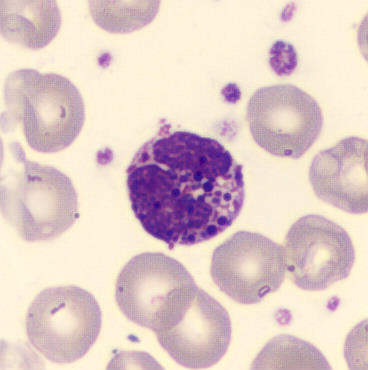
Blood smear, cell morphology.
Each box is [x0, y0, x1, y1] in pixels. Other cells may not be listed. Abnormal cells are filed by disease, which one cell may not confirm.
[124, 124, 247, 249]: basophil